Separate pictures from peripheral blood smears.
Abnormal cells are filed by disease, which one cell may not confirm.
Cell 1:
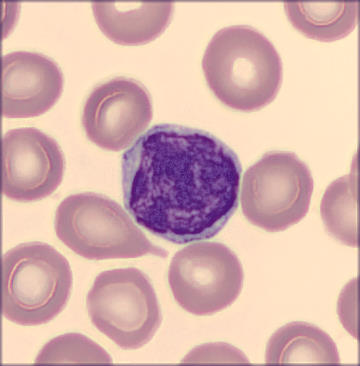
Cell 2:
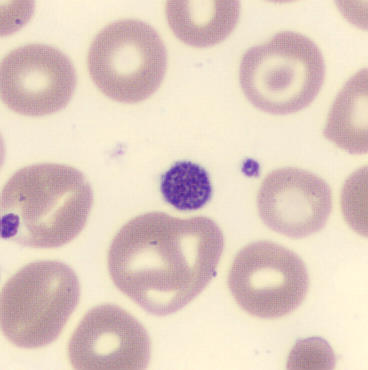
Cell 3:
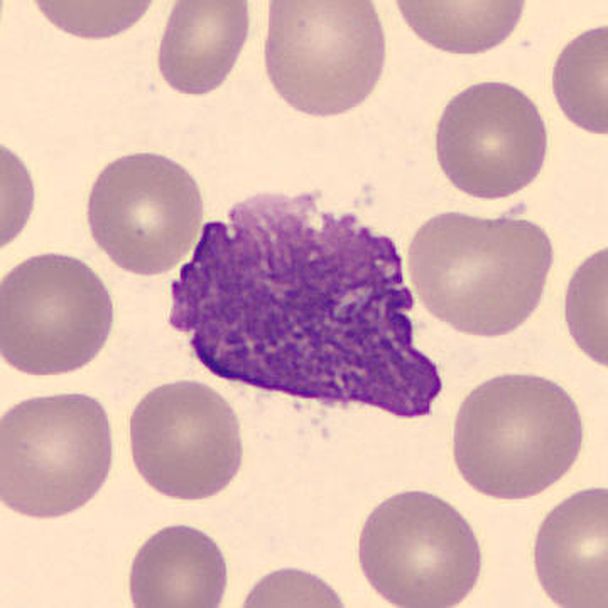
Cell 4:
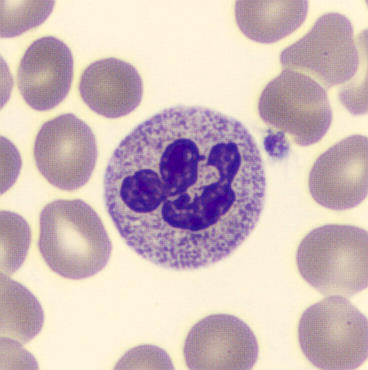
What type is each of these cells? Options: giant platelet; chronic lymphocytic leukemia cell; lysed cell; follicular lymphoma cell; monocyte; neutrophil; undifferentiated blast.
Cell 1: chronic lymphocytic leukemia cell
Cell 2: giant platelet
Cell 3: lysed cell
Cell 4: neutrophil